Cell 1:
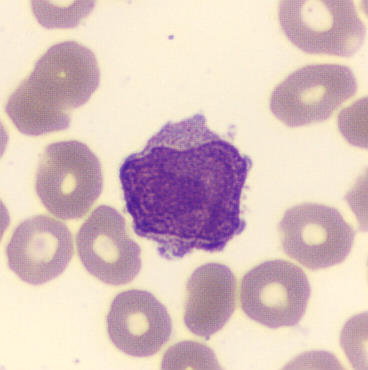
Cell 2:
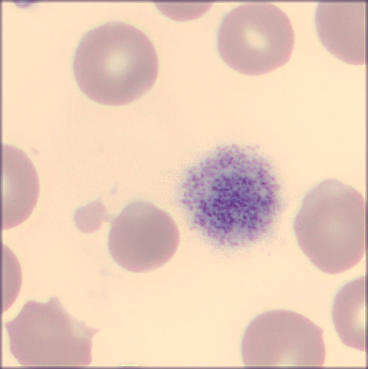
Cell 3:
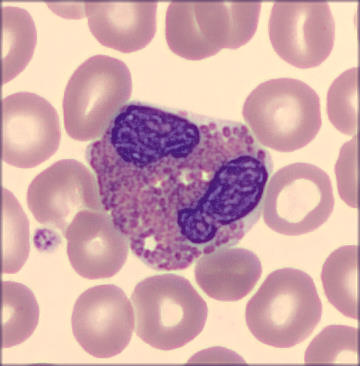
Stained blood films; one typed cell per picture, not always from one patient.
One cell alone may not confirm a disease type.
Cell 1: acute promyelocytic leukemia (AML-M3) cell
Cell 2: giant platelet
Cell 3: eosinophil